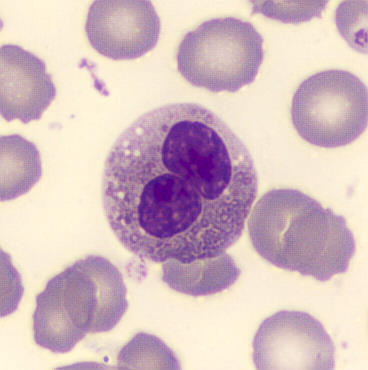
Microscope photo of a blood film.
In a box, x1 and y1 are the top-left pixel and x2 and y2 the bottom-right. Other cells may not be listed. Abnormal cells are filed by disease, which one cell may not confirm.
Eosinophil: x1=98 y1=100 x2=260 y2=271